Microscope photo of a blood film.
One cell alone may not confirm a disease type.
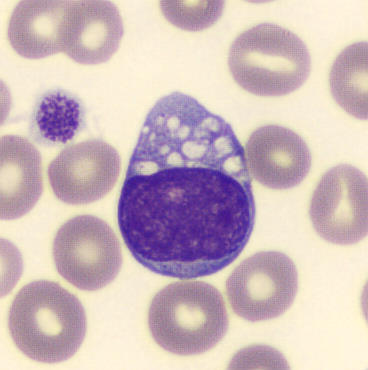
This is a monocyte.